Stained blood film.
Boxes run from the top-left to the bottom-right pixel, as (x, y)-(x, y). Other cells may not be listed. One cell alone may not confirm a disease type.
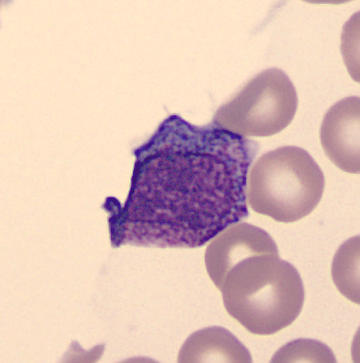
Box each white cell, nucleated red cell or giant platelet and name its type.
Large granular lymphocyte: (100, 116)-(253, 253)